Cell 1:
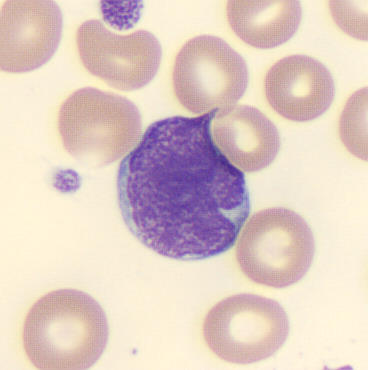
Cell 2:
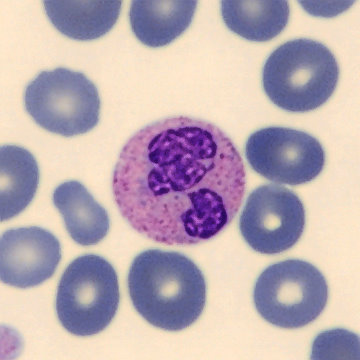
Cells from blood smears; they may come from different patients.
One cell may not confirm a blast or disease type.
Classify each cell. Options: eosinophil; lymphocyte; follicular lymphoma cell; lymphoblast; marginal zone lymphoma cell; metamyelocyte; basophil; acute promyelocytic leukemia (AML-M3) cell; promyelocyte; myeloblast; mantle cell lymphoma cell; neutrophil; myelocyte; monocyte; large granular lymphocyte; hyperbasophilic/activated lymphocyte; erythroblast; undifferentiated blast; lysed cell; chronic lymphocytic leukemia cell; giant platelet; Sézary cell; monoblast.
Cell 1: lymphoblast
Cell 2: neutrophil